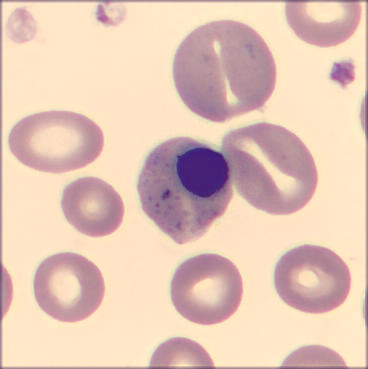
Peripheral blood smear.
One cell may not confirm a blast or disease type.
This is an erythroblast.